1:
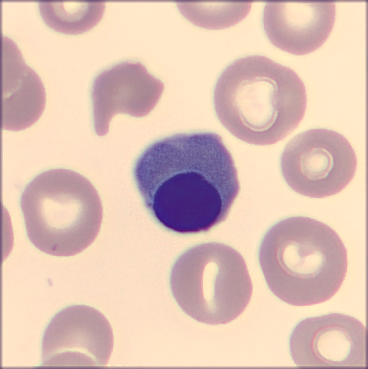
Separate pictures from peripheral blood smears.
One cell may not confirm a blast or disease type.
Erythroblast.
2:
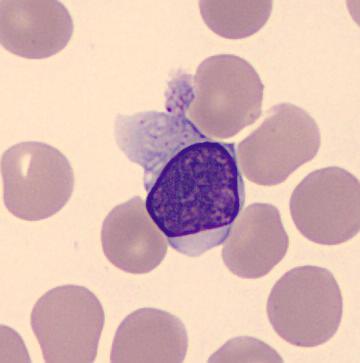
Large granular lymphocyte.
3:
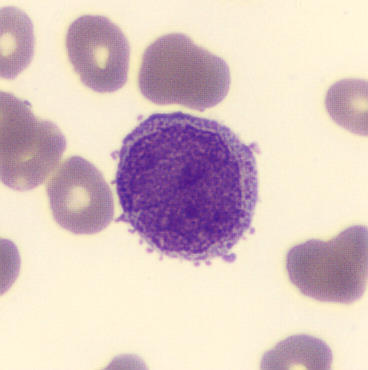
Acute promyelocytic leukemia (AML-M3) cell.
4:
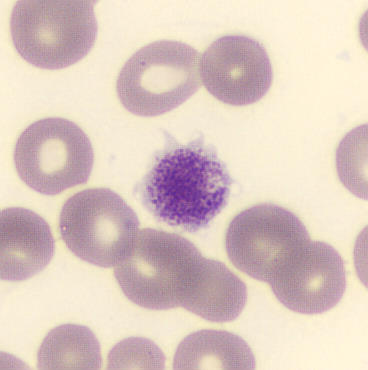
Giant platelet.